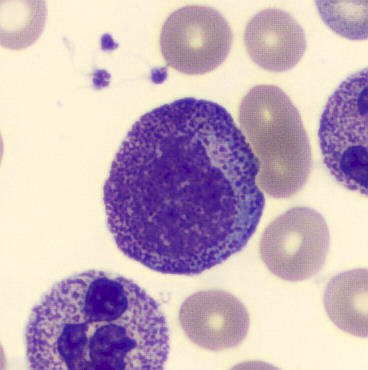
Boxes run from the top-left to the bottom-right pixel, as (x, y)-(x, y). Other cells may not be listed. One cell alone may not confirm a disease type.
Stained blood film.
Promyelocyte: (99, 98)-(267, 278)